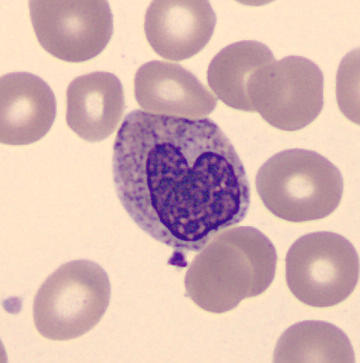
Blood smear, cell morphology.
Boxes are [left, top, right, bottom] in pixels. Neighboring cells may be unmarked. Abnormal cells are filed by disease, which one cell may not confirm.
Metamyelocyte: [110, 107, 249, 251]